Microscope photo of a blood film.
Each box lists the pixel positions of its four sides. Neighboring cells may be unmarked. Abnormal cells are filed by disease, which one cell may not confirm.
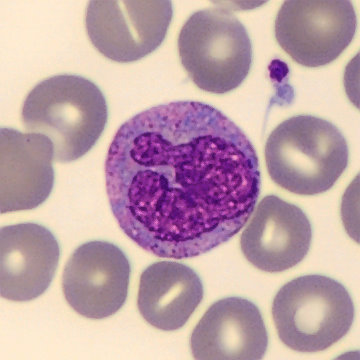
Monocyte: left=101, top=98, right=264, bottom=261